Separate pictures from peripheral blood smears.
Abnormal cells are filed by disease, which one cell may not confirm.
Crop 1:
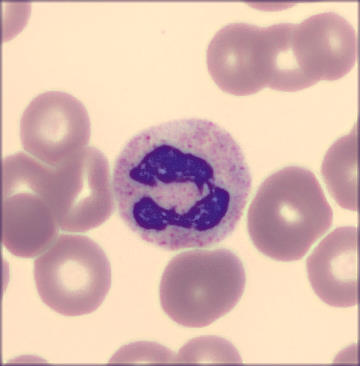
Neutrophil.
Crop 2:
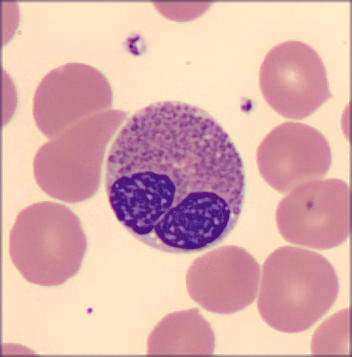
Eosinophil.